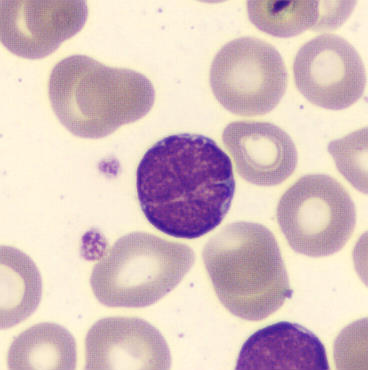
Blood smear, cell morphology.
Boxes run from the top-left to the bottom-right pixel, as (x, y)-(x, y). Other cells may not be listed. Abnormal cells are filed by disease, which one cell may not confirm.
(133, 128)-(237, 240): mantle cell lymphoma cell